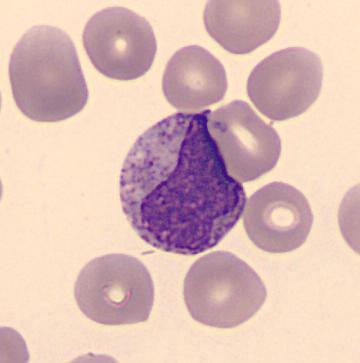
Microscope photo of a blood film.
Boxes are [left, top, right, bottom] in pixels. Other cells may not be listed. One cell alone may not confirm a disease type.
[118, 111, 246, 258]: myelocyte